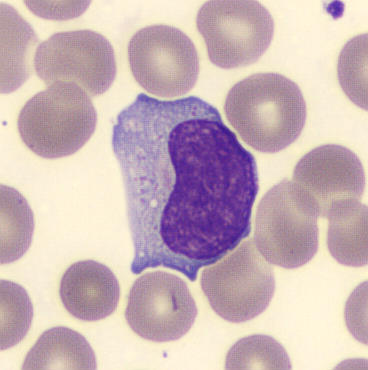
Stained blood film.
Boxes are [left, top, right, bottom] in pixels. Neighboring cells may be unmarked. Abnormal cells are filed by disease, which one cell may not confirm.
[110, 91, 259, 280]: hyperbasophilic/activated lymphocyte